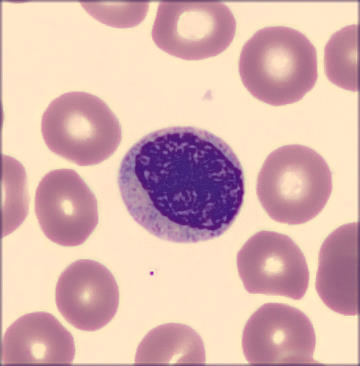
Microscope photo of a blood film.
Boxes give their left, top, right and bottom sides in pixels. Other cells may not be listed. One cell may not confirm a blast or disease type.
Metamyelocyte: left=117, top=123, right=247, bottom=246